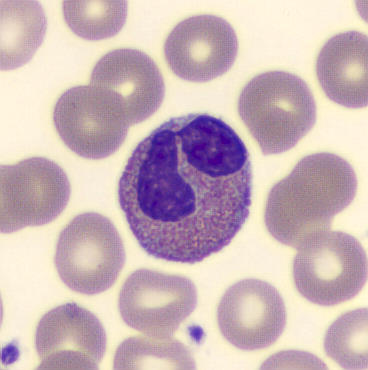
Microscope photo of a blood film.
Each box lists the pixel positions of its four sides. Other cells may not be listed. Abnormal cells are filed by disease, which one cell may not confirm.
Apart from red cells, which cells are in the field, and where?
Eosinophil: left=116, top=110, right=257, bottom=267